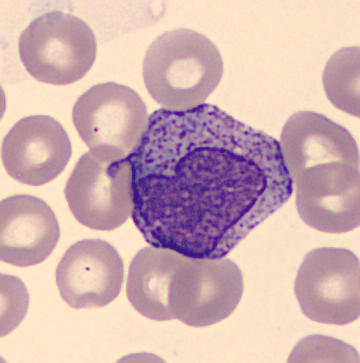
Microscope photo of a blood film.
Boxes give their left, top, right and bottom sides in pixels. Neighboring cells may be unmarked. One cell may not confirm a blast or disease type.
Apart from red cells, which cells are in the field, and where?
Myelocyte: left=126, top=99, right=292, bottom=262